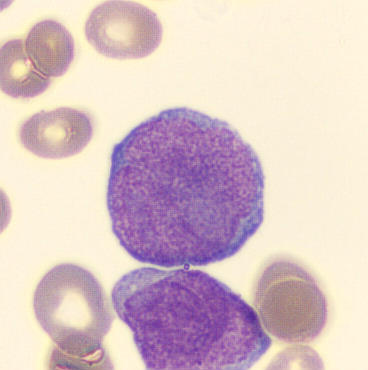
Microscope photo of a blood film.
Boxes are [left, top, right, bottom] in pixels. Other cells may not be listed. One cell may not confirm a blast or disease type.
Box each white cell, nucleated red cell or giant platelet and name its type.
Acute promyelocytic leukemia (AML-M3) cell: [65, 265, 276, 345]
Acute promyelocytic leukemia (AML-M3) cell: [102, 105, 269, 271]